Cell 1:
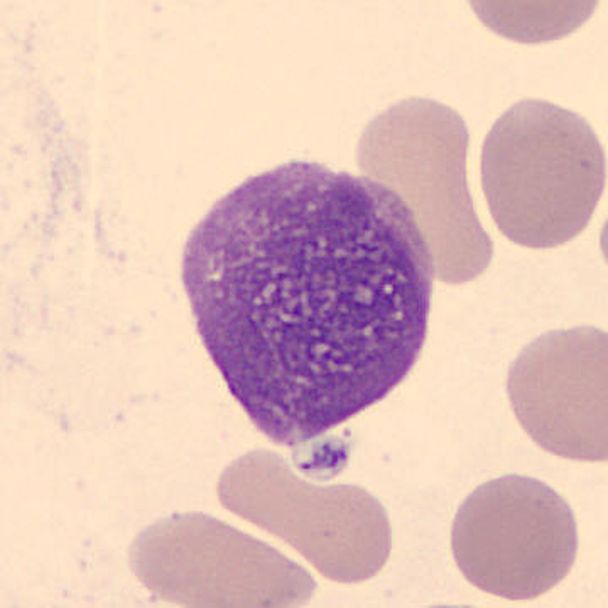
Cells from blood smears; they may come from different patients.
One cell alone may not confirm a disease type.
Lysed cell.
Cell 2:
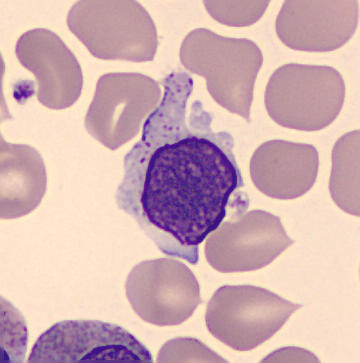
Large granular lymphocyte.
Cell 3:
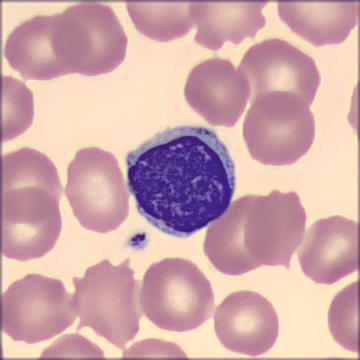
Chronic lymphocytic leukemia cell.